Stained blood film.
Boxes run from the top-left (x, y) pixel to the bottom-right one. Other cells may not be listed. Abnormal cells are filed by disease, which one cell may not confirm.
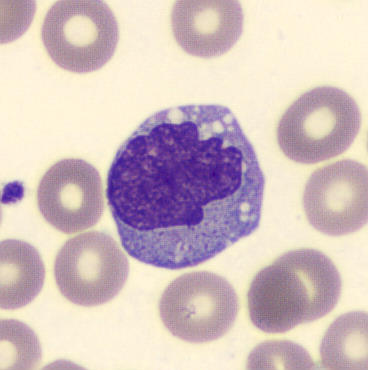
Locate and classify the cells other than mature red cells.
Monocyte: (103, 100) to (268, 272)